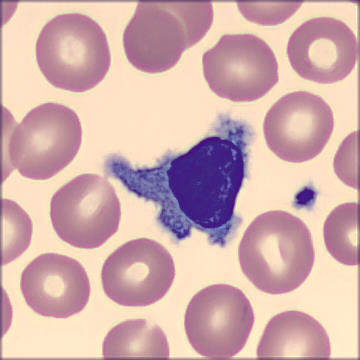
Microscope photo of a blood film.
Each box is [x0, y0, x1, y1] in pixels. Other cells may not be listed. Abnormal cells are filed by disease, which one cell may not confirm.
[122, 115, 254, 247]: large granular lymphocyte